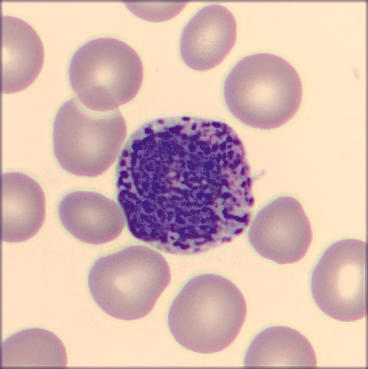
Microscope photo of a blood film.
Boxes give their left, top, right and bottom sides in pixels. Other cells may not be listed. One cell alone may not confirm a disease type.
Basophil: left=112, top=113, right=255, bottom=258